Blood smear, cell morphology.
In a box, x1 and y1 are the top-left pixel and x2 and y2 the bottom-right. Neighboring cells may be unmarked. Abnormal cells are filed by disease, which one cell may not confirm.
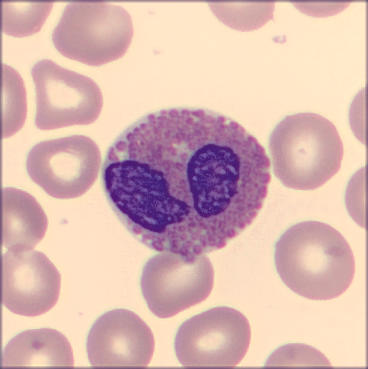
Eosinophil: x1=101 y1=103 x2=272 y2=261